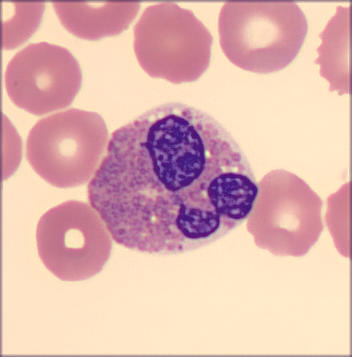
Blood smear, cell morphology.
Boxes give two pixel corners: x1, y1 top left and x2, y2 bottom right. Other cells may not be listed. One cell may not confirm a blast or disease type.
Eosinophil: x1=88 y1=101 x2=256 y2=257